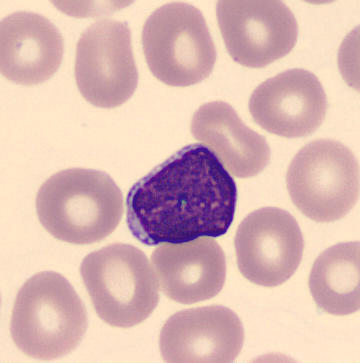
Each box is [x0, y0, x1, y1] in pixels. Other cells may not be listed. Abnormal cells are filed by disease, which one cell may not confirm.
Blood smear, cell morphology.
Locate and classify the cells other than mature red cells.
Chronic lymphocytic leukemia cell: [124, 141, 239, 246]